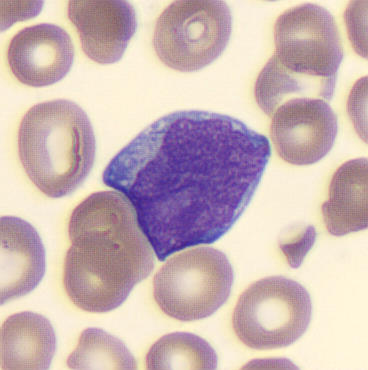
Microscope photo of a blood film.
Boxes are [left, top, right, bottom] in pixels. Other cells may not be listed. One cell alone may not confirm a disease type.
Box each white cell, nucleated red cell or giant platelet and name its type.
Myeloblast: [101, 104, 275, 264]